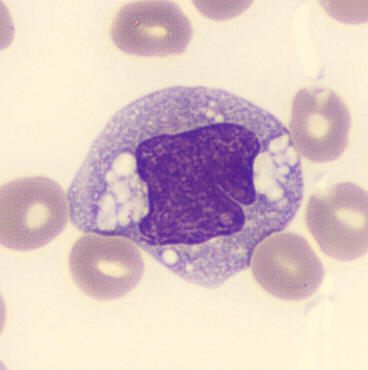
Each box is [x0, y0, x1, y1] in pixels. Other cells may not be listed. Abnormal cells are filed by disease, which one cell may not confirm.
Microscope photo of a blood film.
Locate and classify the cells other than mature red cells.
Monocyte: [70, 82, 303, 290]